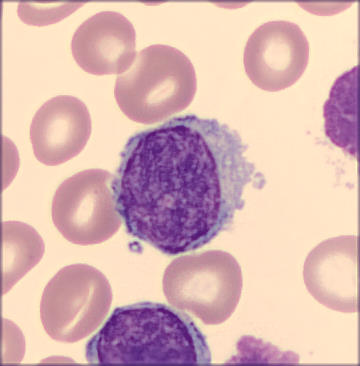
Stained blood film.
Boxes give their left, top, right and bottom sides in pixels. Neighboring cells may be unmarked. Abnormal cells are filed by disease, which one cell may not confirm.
Chronic lymphocytic leukemia cell: left=110, top=114, right=251, bottom=257